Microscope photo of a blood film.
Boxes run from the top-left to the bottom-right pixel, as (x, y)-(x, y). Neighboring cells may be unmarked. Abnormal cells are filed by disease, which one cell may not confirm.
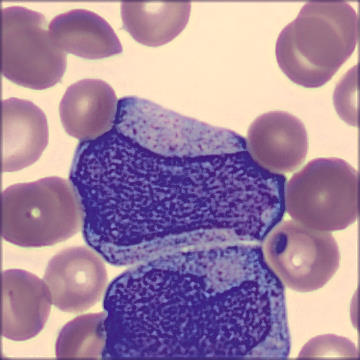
Acute promyelocytic leukemia (AML-M3) cell: (68, 102)-(280, 360)
Monocyte: (79, 261)-(313, 353)